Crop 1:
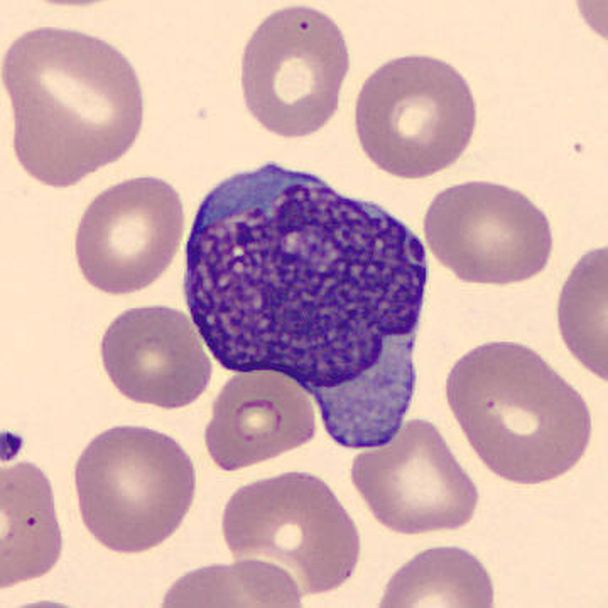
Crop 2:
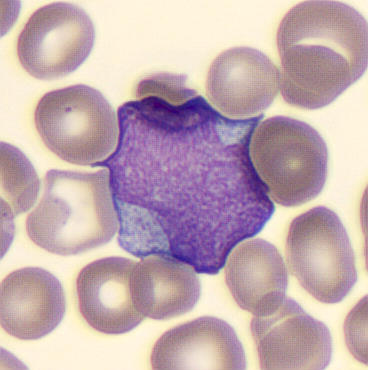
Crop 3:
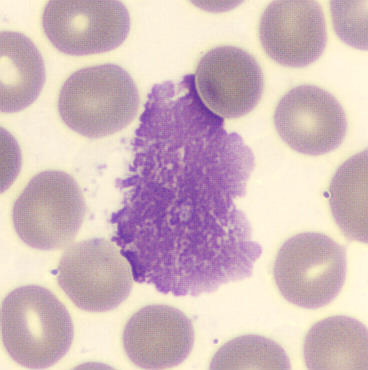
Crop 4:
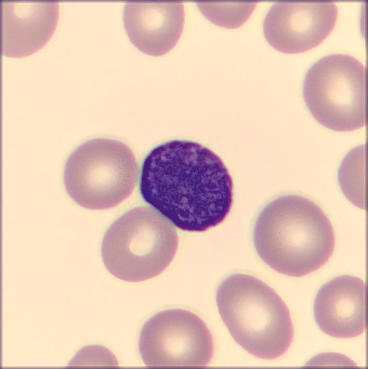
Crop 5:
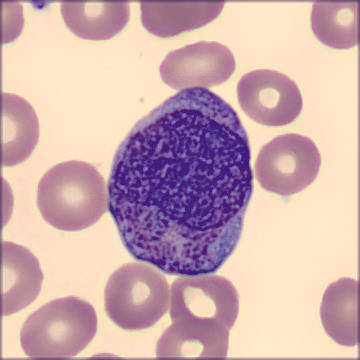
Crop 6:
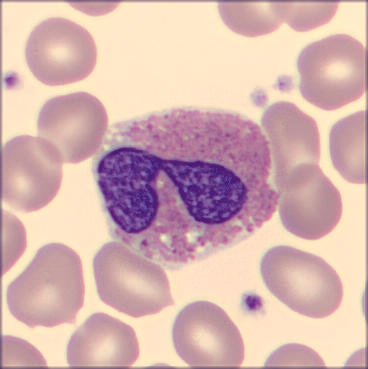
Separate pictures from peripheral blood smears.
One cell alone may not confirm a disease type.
Crop 1: monoblast
Crop 2: myeloblast
Crop 3: lysed cell
Crop 4: lymphoblast
Crop 5: acute promyelocytic leukemia (AML-M3) cell
Crop 6: eosinophil